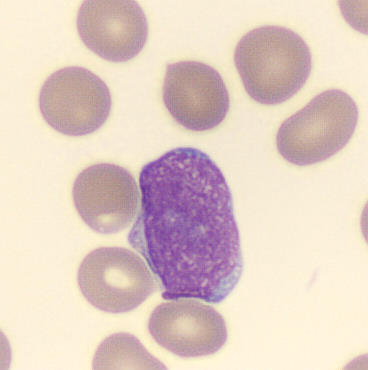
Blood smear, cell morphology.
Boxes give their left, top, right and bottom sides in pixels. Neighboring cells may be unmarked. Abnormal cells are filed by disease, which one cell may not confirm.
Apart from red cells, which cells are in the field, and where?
Undifferentiated blast: left=127, top=143, right=246, bottom=307